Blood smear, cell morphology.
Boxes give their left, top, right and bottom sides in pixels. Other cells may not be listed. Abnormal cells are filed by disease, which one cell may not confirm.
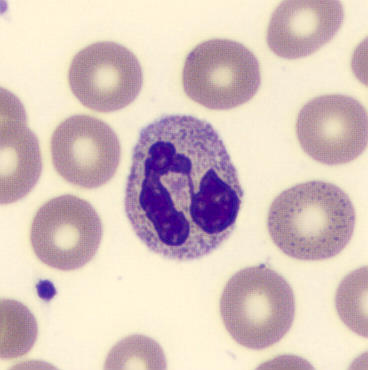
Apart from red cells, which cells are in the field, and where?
Neutrophil: left=122, top=112, right=246, bottom=264